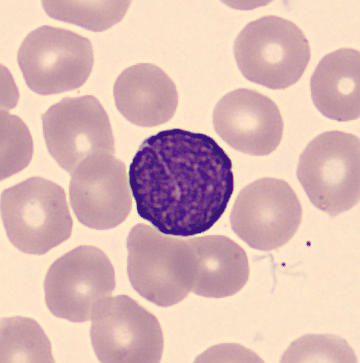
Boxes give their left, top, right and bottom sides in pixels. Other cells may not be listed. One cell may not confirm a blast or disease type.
Peripheral blood smear.
Follicular lymphoma cell: left=126, top=126, right=234, bottom=236